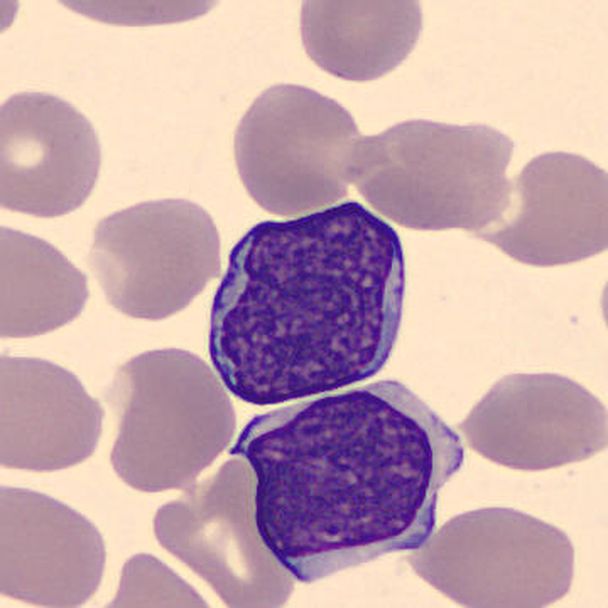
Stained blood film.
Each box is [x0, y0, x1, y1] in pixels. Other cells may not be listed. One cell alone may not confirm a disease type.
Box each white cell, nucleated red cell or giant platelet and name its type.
Marginal zone lymphoma cell: [209, 199, 410, 406]
Marginal zone lymphoma cell: [237, 379, 464, 580]